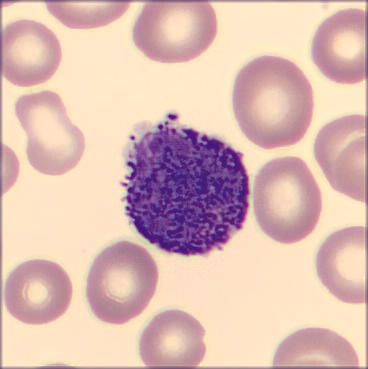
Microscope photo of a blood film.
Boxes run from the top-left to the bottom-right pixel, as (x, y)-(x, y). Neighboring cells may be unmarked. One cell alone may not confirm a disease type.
Basophil: (118, 115)-(252, 259)